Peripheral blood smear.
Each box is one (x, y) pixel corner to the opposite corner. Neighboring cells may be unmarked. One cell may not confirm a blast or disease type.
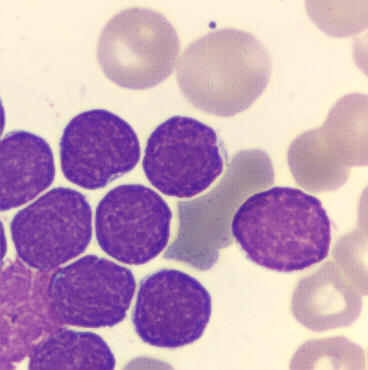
4 cells are marked: follicular lymphoma cell (4).
Follicular lymphoma cell: (46, 253) to (136, 328)
Follicular lymphoma cell: (49, 90) to (136, 177)
Follicular lymphoma cell: (140, 114) to (226, 197)
Follicular lymphoma cell: (232, 185) to (333, 273)